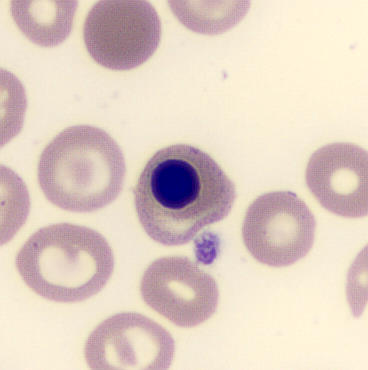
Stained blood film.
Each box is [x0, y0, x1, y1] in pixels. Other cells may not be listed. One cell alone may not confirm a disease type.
Erythroblast: [134, 140, 235, 245]